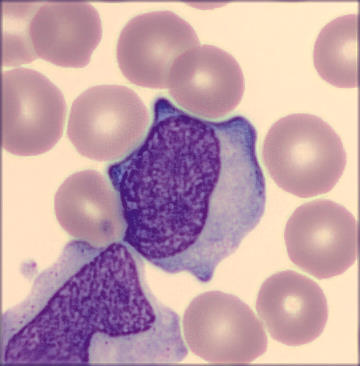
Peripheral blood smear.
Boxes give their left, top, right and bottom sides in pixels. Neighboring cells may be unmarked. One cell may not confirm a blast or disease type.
Hyperbasophilic/activated lymphocyte: left=105, top=98, right=269, bottom=279